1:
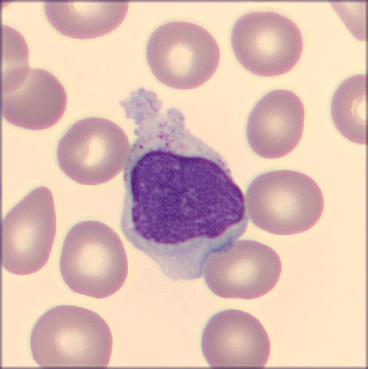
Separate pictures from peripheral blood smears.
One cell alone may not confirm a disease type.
Large granular lymphocyte.
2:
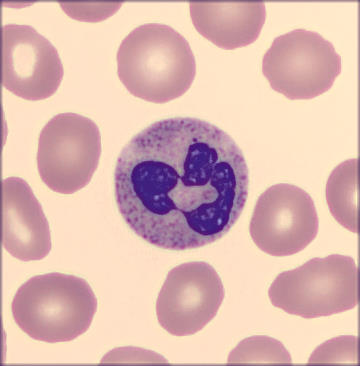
Neutrophil.
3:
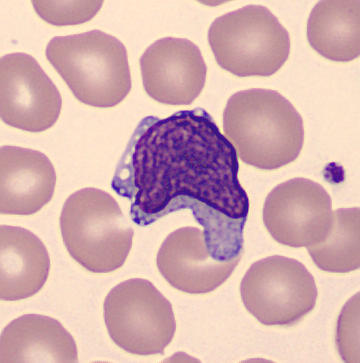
Hyperbasophilic/activated lymphocyte.
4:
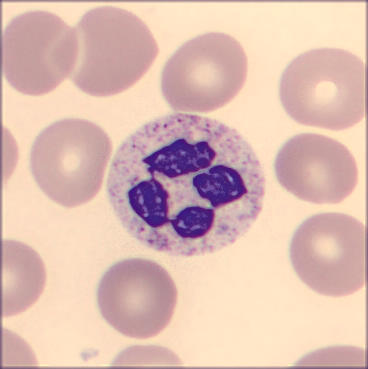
Neutrophil.